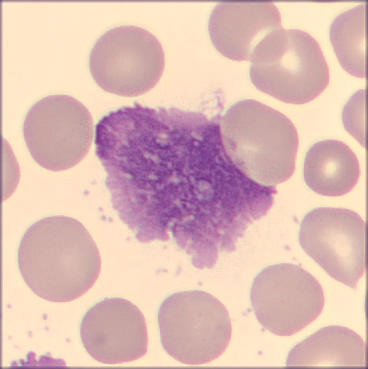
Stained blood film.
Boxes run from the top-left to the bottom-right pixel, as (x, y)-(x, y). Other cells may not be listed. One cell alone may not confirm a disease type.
(94, 102)-(270, 267): lysed cell